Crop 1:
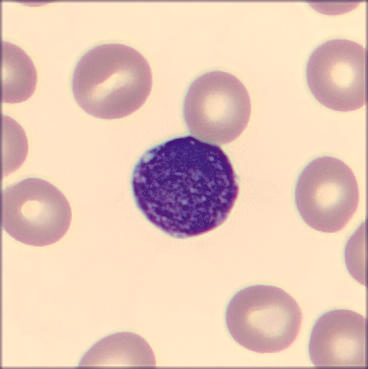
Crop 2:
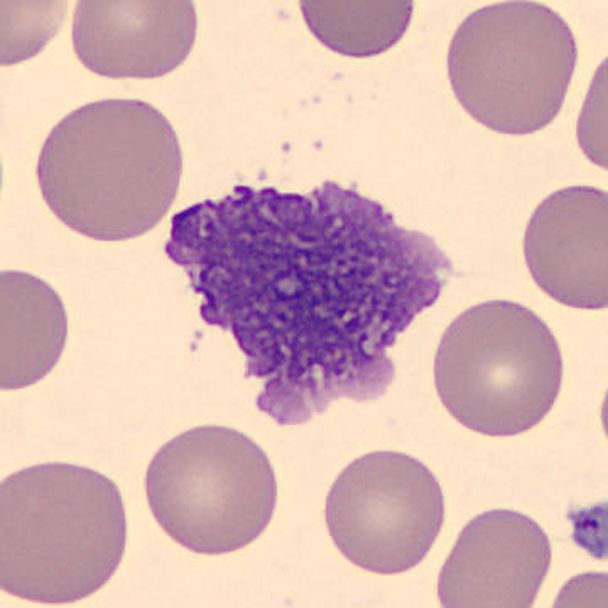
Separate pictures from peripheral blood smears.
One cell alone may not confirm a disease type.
Crop 1: lymphoblast
Crop 2: lysed cell